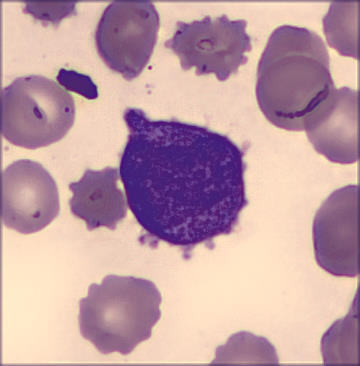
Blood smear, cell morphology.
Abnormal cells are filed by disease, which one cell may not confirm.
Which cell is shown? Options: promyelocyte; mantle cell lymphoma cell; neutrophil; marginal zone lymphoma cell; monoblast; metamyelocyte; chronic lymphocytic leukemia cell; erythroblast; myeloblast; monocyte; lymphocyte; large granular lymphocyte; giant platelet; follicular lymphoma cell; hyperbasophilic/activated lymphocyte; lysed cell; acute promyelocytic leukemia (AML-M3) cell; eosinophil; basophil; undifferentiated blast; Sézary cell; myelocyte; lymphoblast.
The cell is an acute promyelocytic leukemia (AML-M3) cell.